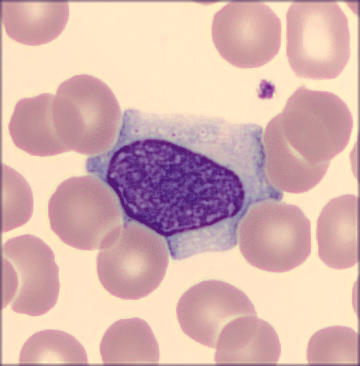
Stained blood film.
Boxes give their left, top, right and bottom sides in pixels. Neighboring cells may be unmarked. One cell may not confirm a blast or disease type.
left=89, top=108, right=268, bottom=261: hyperbasophilic/activated lymphocyte